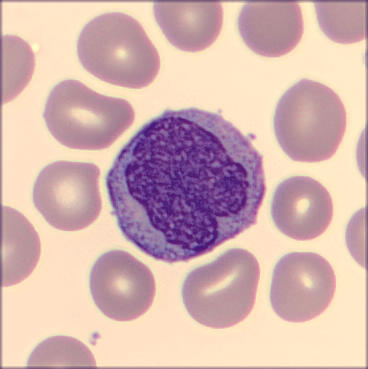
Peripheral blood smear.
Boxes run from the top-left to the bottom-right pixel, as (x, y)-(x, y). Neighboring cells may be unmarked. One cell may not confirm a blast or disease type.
Monocyte: (104, 106)-(267, 264)